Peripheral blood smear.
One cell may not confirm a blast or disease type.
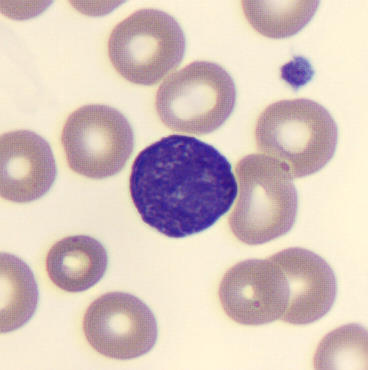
Lymphoblast.